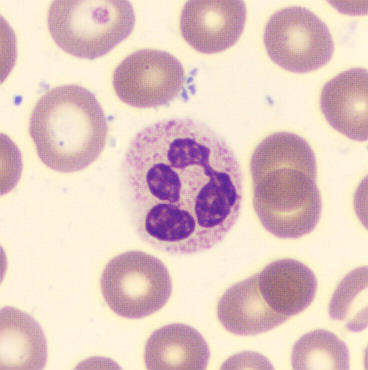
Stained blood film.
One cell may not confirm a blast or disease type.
This is a neutrophil.